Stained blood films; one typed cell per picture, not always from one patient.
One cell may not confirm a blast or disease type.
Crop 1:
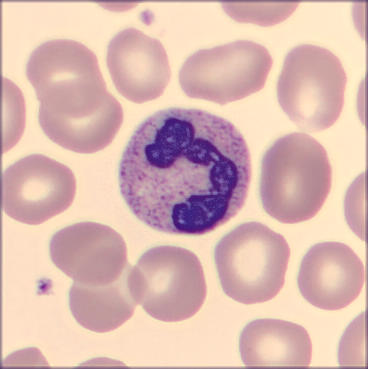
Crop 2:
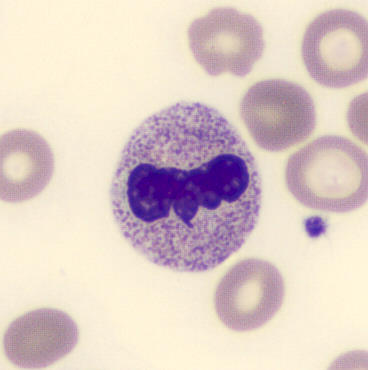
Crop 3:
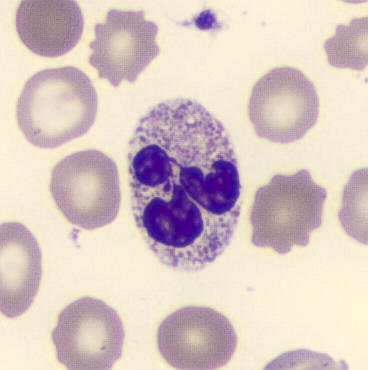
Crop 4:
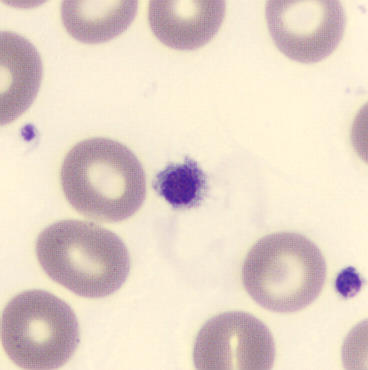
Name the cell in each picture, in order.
Crop 1: neutrophil
Crop 2: neutrophil
Crop 3: neutrophil
Crop 4: giant platelet